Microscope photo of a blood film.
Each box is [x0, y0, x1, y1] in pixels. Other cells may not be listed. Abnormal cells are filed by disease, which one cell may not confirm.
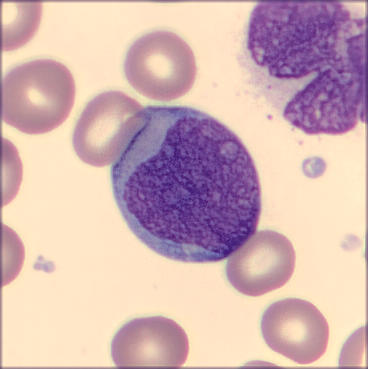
Monoblast: [109, 105, 263, 265]
Lysed cell: [233, 5, 368, 126]